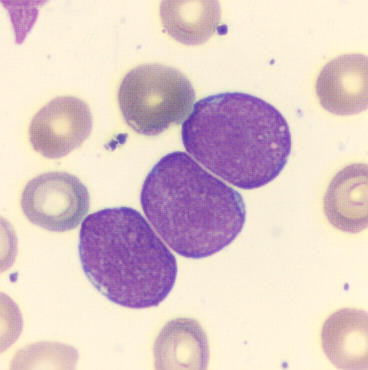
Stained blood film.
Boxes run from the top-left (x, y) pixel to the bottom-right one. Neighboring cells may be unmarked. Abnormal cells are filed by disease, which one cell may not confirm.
3 cells are marked: lymphoblast (3).
Lymphoblast: (76, 204) to (176, 310)
Lymphoblast: (138, 151) to (246, 258)
Lymphoblast: (181, 89) to (294, 190)